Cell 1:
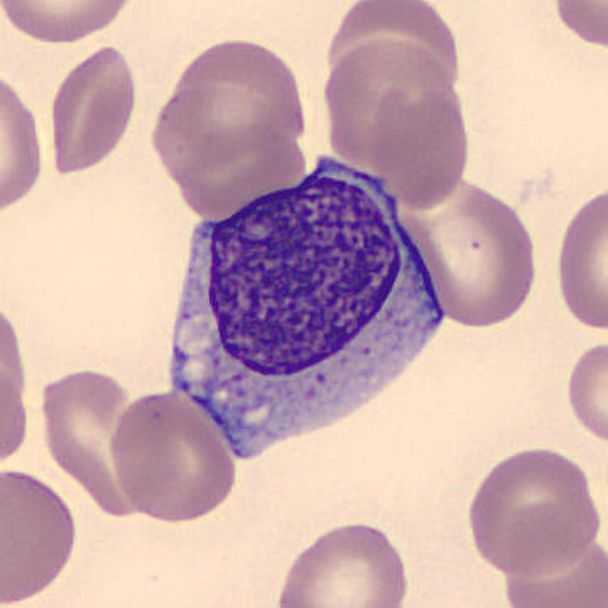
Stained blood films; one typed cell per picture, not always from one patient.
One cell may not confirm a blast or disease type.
Myeloblast.
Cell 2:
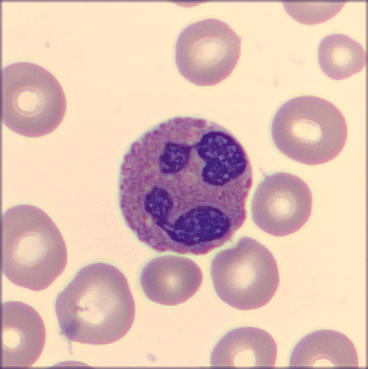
Eosinophil.